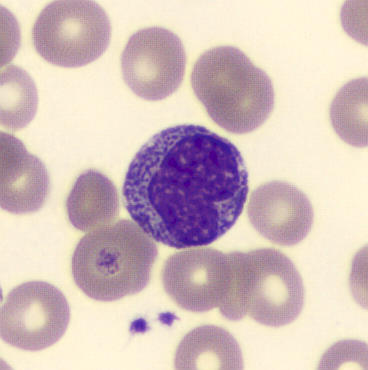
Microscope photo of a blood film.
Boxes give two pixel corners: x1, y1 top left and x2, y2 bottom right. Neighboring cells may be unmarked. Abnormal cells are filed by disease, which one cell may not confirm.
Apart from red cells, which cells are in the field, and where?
Metamyelocyte: x1=122 y1=121 x2=252 y2=250